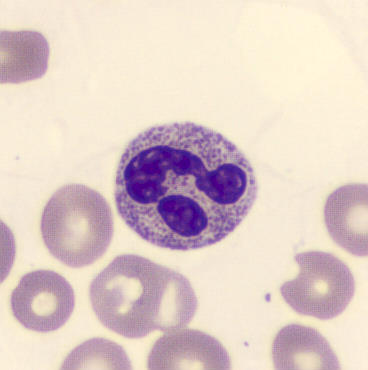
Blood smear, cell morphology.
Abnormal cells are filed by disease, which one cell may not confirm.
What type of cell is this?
Neutrophil.